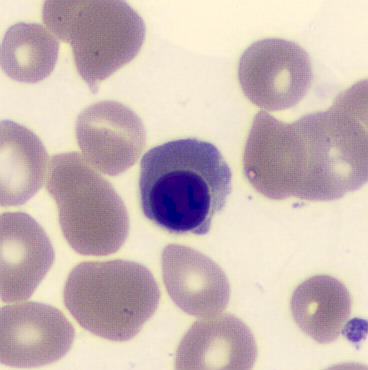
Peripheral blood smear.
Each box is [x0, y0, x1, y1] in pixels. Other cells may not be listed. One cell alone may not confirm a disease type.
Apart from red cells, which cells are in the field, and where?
Erythroblast: [137, 134, 233, 238]